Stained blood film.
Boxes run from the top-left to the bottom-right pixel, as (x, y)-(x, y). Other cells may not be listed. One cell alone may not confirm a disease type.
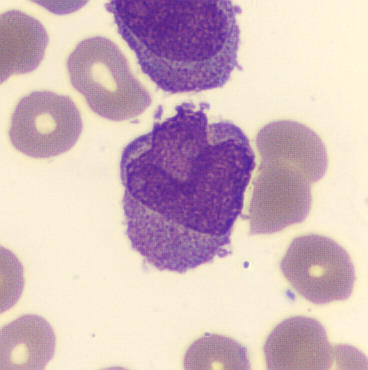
(113, 101)-(257, 276): acute promyelocytic leukemia (AML-M3) cell